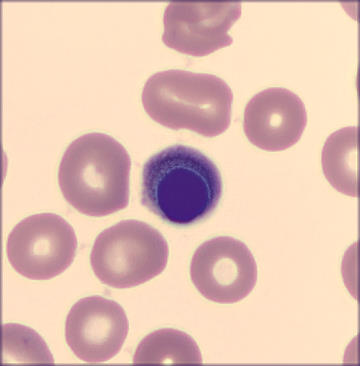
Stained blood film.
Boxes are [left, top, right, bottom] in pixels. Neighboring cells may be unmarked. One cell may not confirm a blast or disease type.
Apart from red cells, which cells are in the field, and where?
Erythroblast: [137, 144, 224, 225]